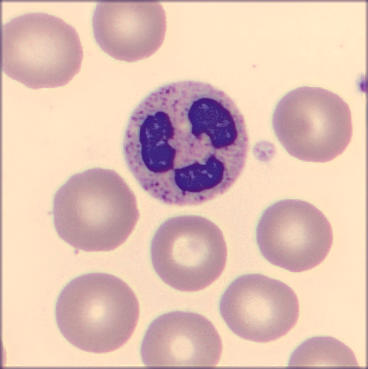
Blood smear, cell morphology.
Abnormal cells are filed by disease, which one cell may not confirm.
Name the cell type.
Neutrophil.